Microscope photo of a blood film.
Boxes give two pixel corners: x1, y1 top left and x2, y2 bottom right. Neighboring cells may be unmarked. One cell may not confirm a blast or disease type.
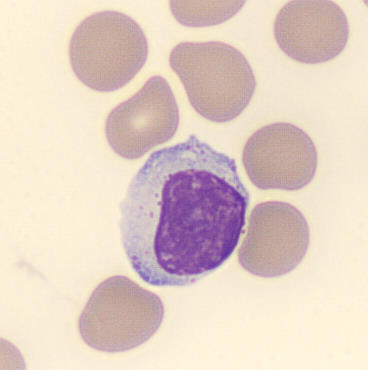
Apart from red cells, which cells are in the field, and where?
Large granular lymphocyte: x1=116 y1=136 x2=251 y2=289